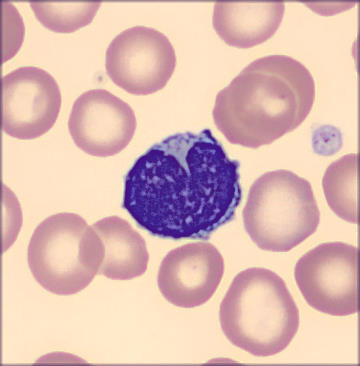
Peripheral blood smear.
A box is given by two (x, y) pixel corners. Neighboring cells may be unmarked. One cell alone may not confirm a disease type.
Follicular lymphoma cell: (122, 126)-(241, 240)